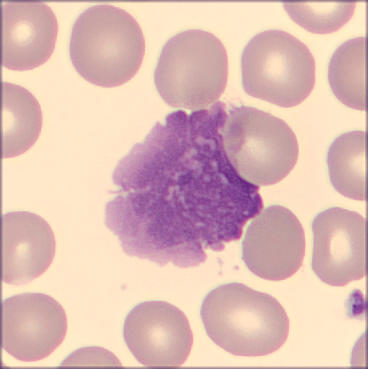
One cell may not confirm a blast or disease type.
Blood smear, cell morphology.
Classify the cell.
The cell is a lysed cell.